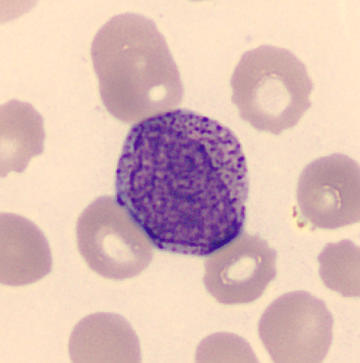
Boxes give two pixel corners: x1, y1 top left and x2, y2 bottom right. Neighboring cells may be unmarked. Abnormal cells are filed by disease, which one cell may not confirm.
Stained blood film.
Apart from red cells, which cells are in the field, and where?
Myelocyte: x1=112 y1=107 x2=252 y2=257